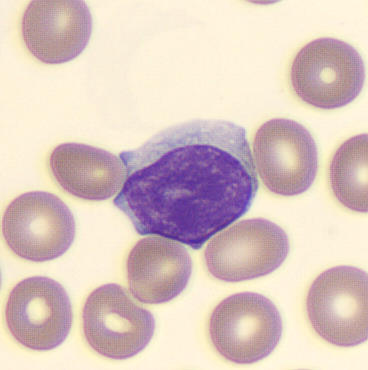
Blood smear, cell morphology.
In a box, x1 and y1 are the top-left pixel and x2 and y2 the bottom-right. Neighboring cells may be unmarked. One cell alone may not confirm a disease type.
Chronic lymphocytic leukemia cell: x1=113 y1=117 x2=262 y2=250